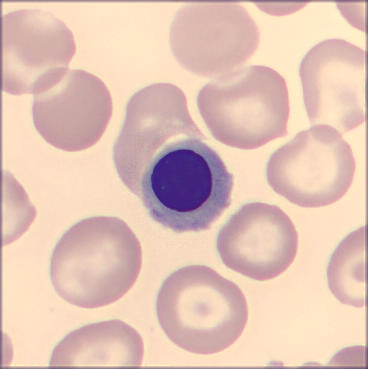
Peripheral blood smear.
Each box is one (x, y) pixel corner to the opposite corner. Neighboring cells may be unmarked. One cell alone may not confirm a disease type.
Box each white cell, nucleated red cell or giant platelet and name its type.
Erythroblast: (116, 91) to (232, 233)